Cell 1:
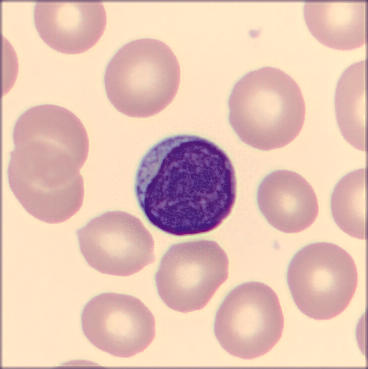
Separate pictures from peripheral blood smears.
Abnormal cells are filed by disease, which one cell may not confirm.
Lymphocyte.
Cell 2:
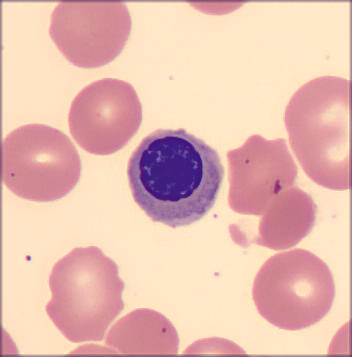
Erythroblast.